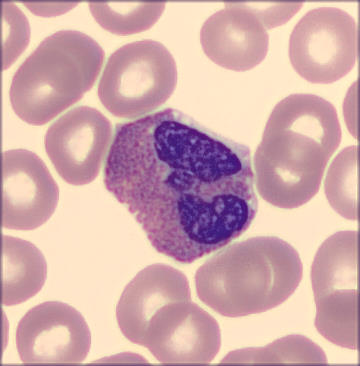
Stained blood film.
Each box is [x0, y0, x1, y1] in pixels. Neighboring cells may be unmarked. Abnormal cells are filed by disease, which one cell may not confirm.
[102, 106, 257, 264]: eosinophil